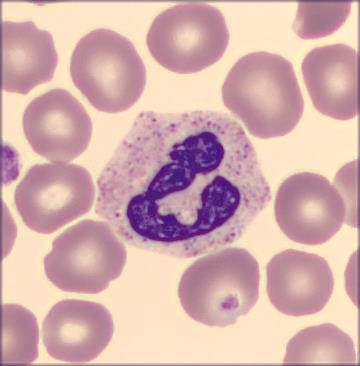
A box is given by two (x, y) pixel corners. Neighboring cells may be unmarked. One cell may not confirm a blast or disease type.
Blood smear, cell morphology.
Neutrophil: (93, 107)-(270, 260)